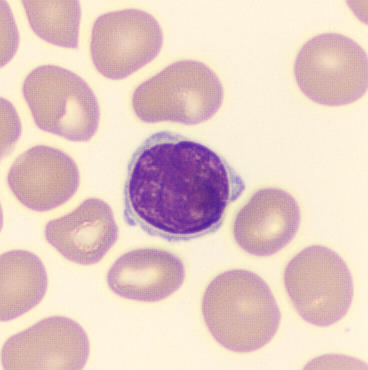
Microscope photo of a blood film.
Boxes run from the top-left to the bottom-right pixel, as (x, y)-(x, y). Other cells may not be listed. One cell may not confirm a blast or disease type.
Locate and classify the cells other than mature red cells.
Sézary cell: (123, 127)-(242, 245)